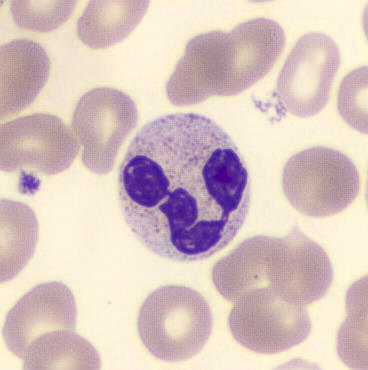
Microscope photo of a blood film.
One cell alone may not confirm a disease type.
This is a neutrophil.